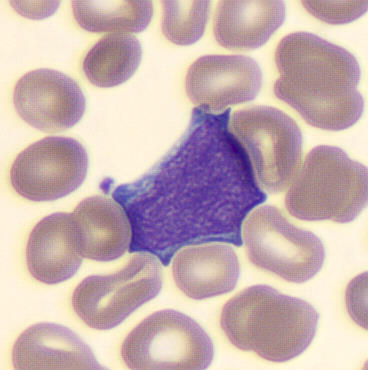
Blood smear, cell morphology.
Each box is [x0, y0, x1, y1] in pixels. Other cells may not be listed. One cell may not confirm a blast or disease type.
Undifferentiated blast: [109, 102, 269, 269]